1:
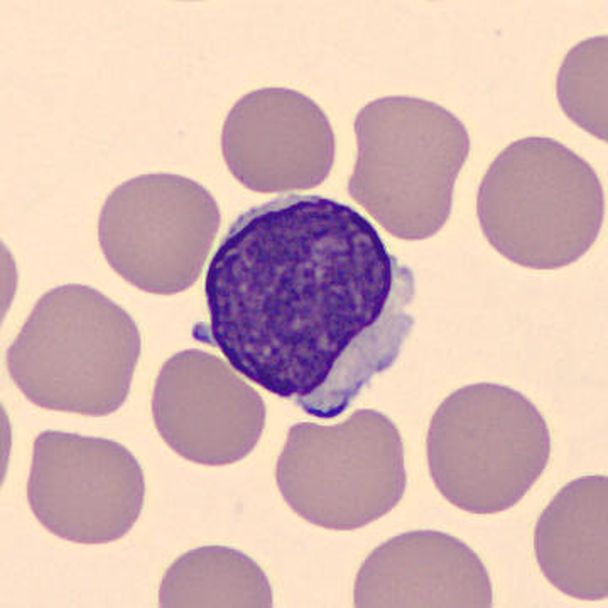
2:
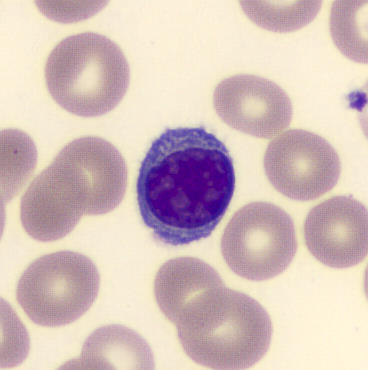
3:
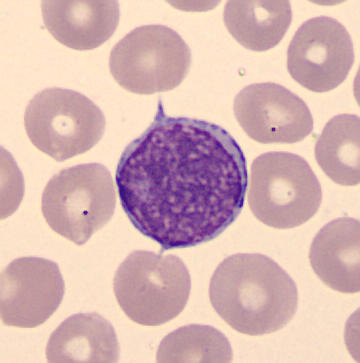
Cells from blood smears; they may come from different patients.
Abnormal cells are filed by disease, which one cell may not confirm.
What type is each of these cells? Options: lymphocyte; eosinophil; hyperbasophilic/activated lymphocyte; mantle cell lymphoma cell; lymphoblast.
1: lymphocyte
2: lymphocyte
3: mantle cell lymphoma cell